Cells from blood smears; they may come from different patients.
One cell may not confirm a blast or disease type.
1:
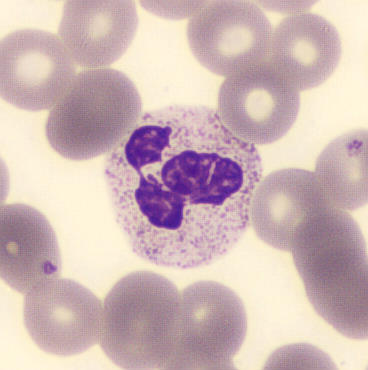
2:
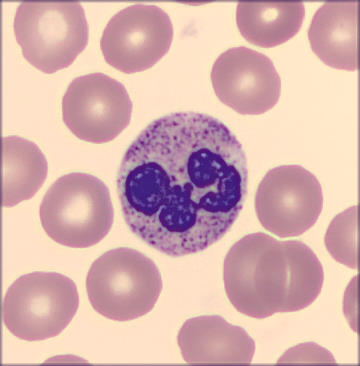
1: neutrophil
2: neutrophil